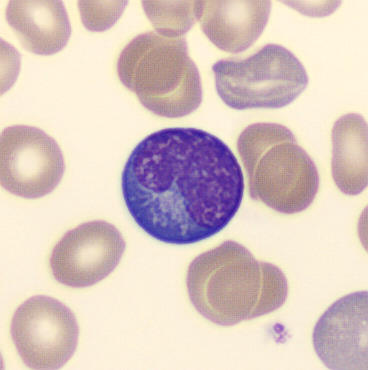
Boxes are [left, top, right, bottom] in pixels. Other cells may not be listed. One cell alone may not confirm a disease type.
Peripheral blood smear.
Hyperbasophilic/activated lymphocyte: [116, 121, 247, 250]